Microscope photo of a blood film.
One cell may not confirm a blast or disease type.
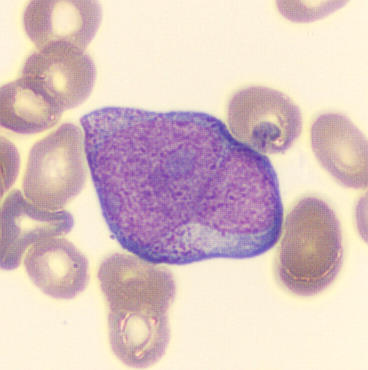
The cell is an acute promyelocytic leukemia (AML-M3) cell.